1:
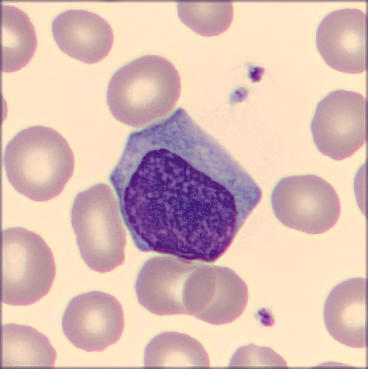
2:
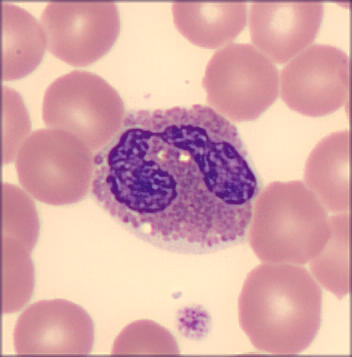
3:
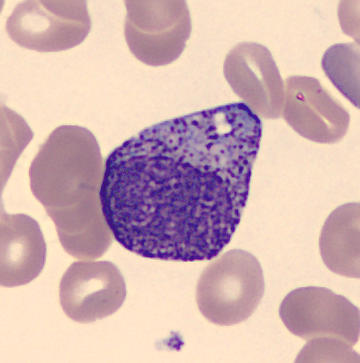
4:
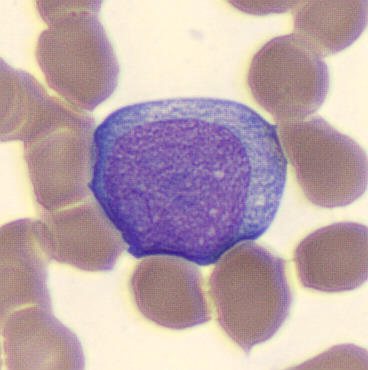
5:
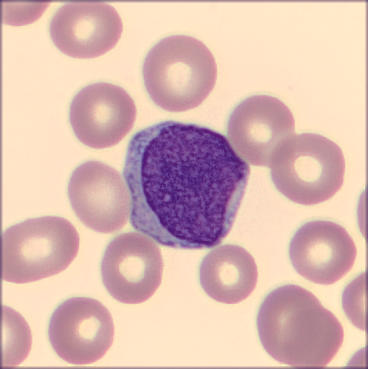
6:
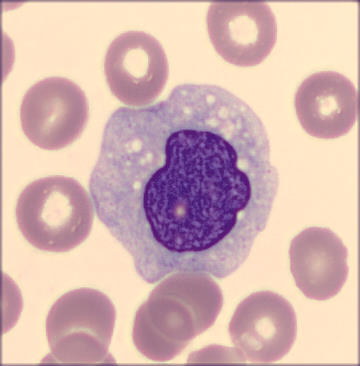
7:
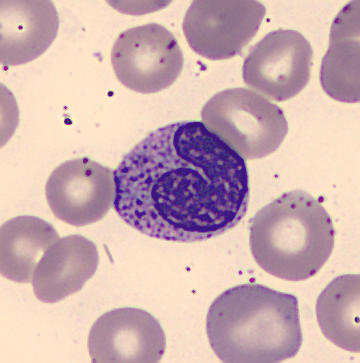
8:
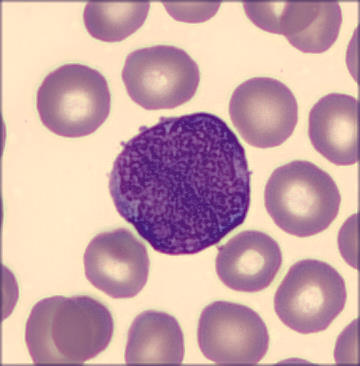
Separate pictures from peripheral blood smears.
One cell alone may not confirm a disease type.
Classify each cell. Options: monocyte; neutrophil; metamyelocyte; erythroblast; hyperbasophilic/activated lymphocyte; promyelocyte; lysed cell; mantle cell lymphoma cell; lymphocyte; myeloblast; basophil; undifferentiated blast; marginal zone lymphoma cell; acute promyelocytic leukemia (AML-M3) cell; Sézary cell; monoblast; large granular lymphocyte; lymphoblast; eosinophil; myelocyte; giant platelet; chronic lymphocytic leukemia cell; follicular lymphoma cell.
1: chronic lymphocytic leukemia cell
2: eosinophil
3: promyelocyte
4: monoblast
5: undifferentiated blast
6: monocyte
7: metamyelocyte
8: acute promyelocytic leukemia (AML-M3) cell